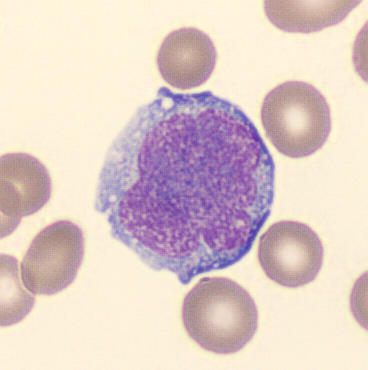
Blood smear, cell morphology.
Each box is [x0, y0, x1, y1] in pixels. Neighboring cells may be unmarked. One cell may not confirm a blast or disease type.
Monoblast: [92, 80, 279, 287]